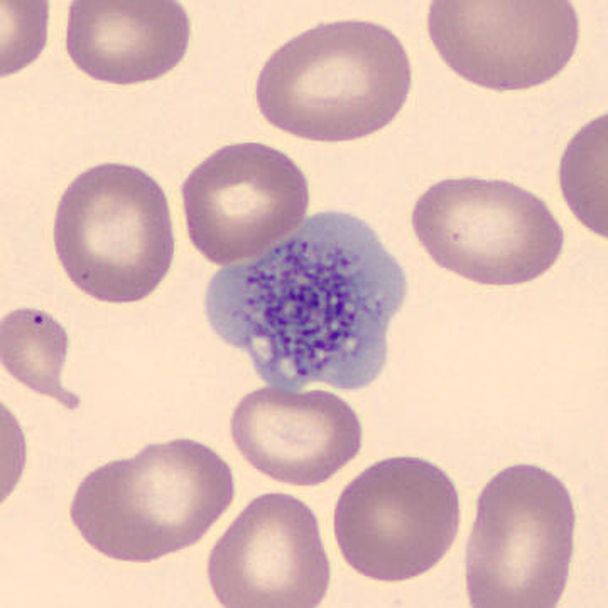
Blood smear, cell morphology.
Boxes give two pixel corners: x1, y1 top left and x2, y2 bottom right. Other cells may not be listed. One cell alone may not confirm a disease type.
Giant platelet: x1=207 y1=209 x2=407 y2=399